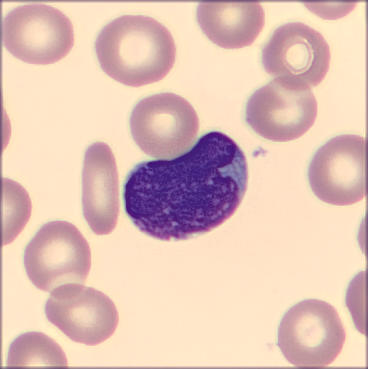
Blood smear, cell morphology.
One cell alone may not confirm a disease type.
This is a lymphoblast.